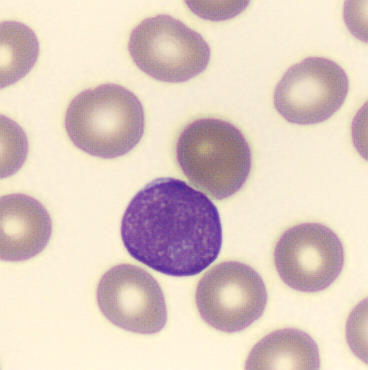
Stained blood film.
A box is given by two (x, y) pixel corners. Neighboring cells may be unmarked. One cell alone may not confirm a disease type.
Undifferentiated blast: (119, 174)-(224, 279)